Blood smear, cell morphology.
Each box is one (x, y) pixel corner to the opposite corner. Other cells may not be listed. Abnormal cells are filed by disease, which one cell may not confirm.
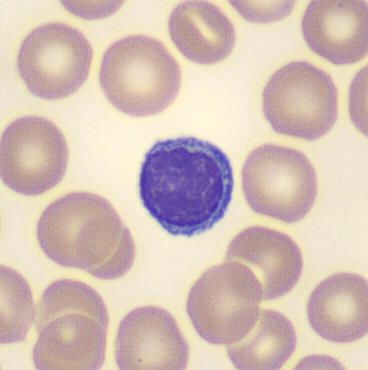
Chronic lymphocytic leukemia cell: (135, 132) to (237, 239)